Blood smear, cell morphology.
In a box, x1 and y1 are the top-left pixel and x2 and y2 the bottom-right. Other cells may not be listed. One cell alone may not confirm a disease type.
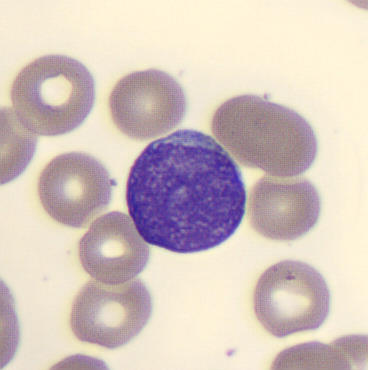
Myeloblast: x1=123 y1=125 x2=248 y2=257